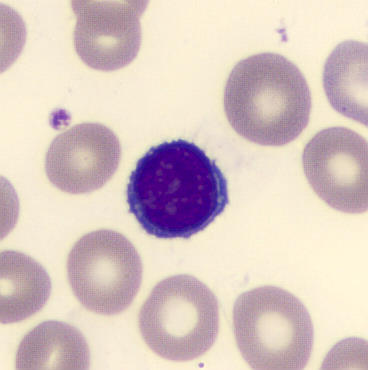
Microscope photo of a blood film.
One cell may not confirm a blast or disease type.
Cell type: lymphocyte.